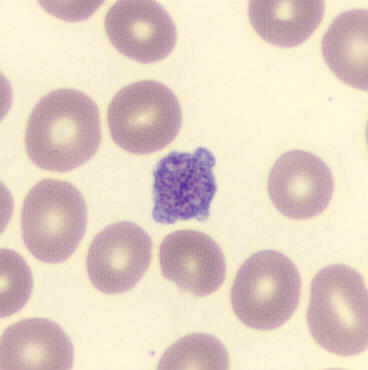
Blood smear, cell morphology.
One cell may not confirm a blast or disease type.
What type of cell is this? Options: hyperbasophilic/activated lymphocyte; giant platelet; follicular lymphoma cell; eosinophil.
The cell is a giant platelet.